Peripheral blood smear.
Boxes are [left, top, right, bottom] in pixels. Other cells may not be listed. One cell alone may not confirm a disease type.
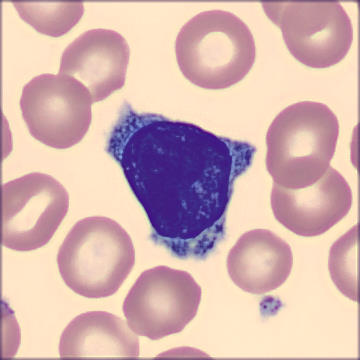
Sézary cell: [103, 109, 252, 261]